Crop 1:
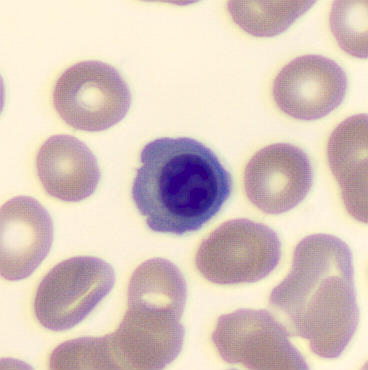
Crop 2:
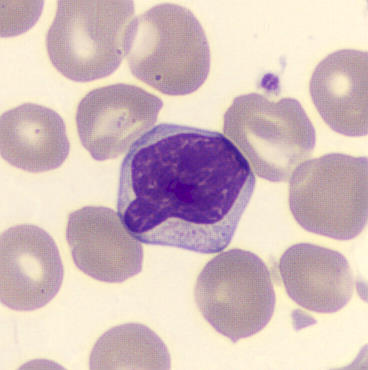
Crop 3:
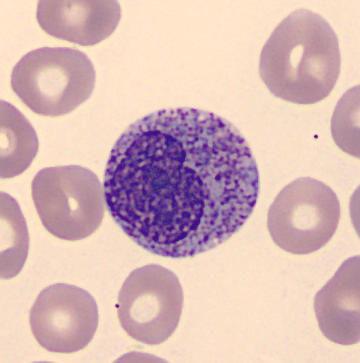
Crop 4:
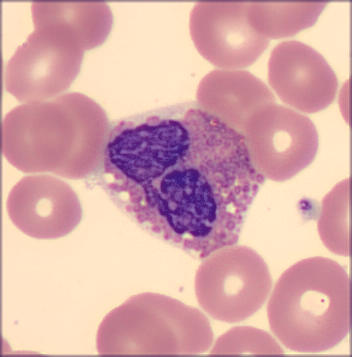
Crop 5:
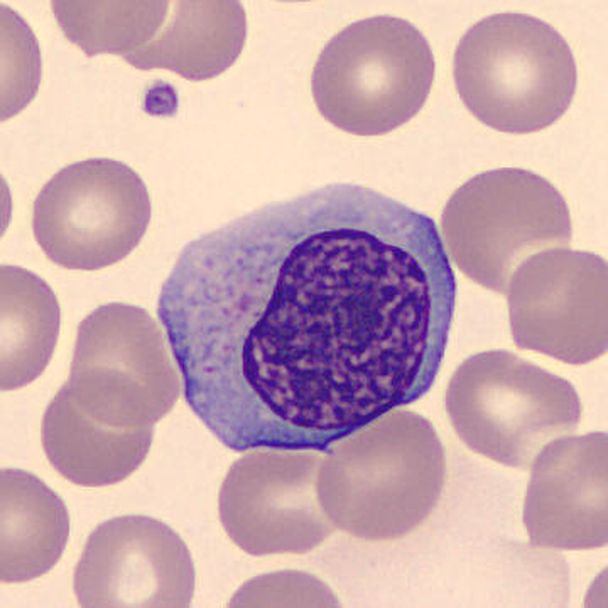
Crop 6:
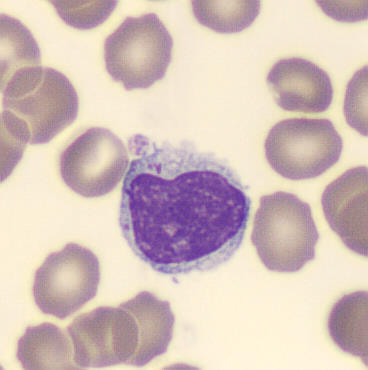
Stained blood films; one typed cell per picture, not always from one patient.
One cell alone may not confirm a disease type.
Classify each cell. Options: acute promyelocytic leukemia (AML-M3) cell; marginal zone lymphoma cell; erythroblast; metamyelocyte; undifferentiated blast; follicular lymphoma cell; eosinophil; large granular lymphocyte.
Crop 1: erythroblast
Crop 2: large granular lymphocyte
Crop 3: metamyelocyte
Crop 4: eosinophil
Crop 5: marginal zone lymphoma cell
Crop 6: large granular lymphocyte